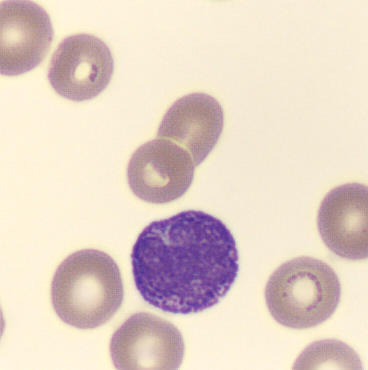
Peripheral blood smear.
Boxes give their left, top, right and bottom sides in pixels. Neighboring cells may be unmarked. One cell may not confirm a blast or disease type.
left=128, top=208, right=242, bottom=316: basophil